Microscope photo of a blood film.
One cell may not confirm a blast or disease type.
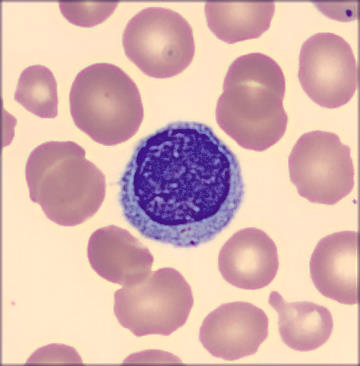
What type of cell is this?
The cell is a lymphocyte.